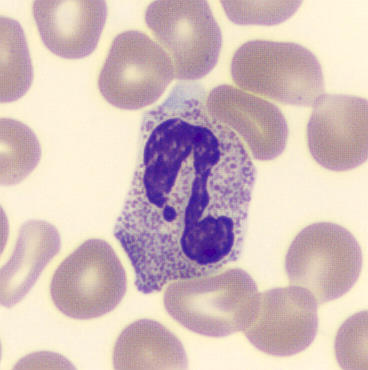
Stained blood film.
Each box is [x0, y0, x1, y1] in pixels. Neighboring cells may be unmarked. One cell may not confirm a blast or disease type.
[112, 82, 257, 297]: neutrophil